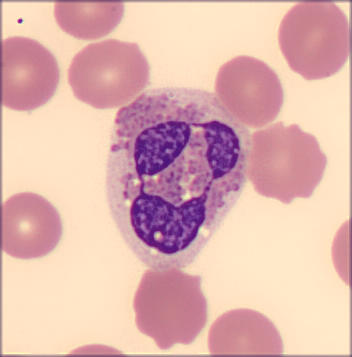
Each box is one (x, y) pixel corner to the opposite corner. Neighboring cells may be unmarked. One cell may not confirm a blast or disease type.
Blood smear, cell morphology.
Eosinophil: (103, 81) to (248, 271)